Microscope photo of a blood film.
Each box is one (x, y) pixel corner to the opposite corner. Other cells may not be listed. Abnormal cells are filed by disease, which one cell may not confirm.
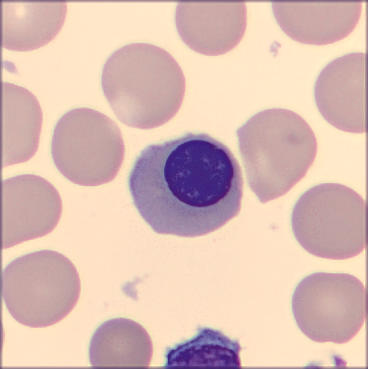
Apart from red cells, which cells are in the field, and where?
Erythroblast: (128, 131) to (242, 238)